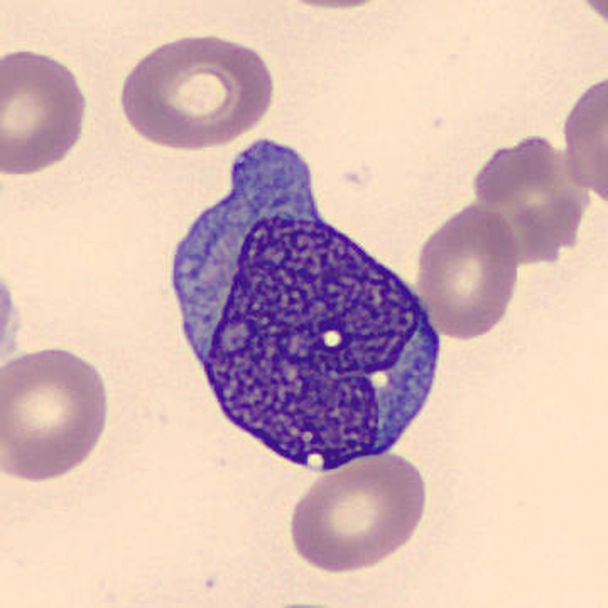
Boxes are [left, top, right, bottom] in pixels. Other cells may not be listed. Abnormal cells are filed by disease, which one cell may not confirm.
Peripheral blood smear.
[170, 142, 440, 474]: myeloblast